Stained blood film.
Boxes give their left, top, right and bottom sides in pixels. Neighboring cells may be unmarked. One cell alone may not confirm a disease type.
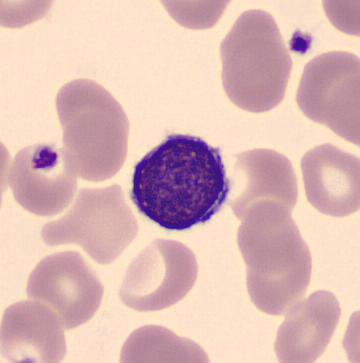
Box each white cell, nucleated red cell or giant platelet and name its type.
Marginal zone lymphoma cell: left=130, top=132, right=229, bottom=231